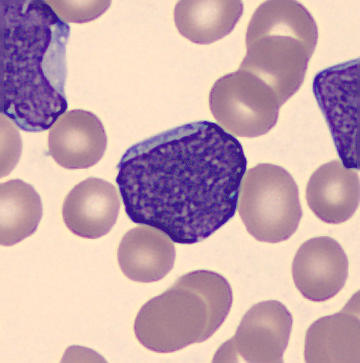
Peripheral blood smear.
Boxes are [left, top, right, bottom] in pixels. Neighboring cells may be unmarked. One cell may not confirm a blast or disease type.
[114, 118, 249, 245]: lymphoblast